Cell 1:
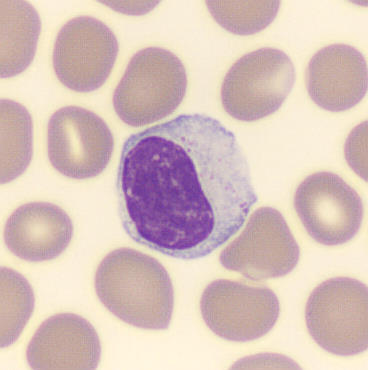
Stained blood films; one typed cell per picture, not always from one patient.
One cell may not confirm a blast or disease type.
Large granular lymphocyte.
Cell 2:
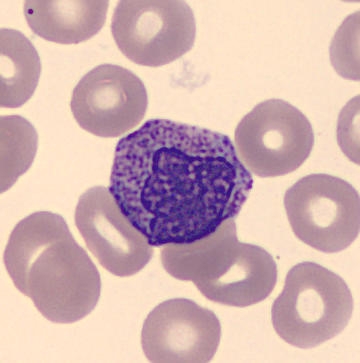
Myelocyte.
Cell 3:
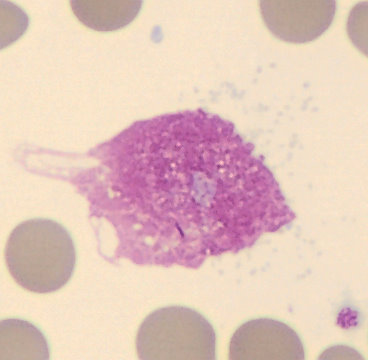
Lysed cell.